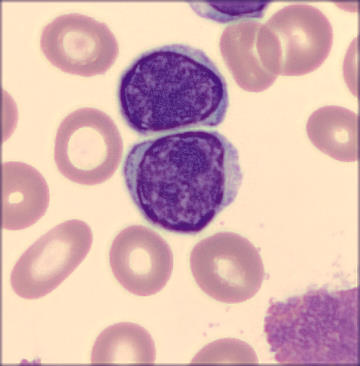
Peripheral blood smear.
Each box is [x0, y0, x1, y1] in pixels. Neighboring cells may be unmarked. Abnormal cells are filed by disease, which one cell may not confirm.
3 cells are marked: chronic lymphocytic leukemia cell (2) and lysed cell (1).
Chronic lymphocytic leukemia cell: [116, 41, 230, 135]
Chronic lymphocytic leukemia cell: [123, 128, 241, 235]
Lysed cell: [230, 279, 360, 366]